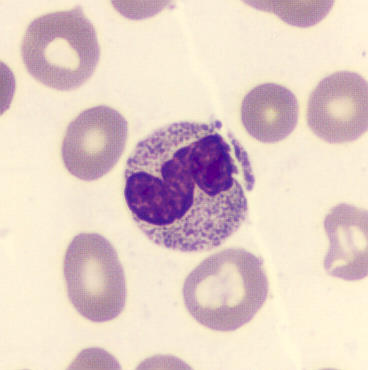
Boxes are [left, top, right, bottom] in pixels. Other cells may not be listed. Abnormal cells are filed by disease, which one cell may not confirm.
Peripheral blood smear.
Neutrophil: [122, 117, 256, 257]